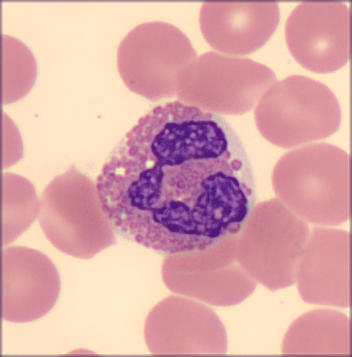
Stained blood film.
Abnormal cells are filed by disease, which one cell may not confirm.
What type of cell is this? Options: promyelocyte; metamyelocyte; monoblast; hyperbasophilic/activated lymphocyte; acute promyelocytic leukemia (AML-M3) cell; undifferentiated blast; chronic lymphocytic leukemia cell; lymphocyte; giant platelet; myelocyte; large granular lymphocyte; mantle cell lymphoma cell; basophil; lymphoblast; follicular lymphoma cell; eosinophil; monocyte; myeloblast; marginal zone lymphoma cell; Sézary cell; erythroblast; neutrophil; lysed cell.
This is an eosinophil.